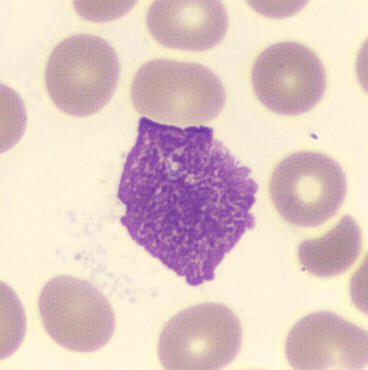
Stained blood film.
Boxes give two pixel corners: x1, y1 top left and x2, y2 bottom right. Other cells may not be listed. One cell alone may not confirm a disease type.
Lysed cell: x1=115 y1=115 x2=258 y2=286